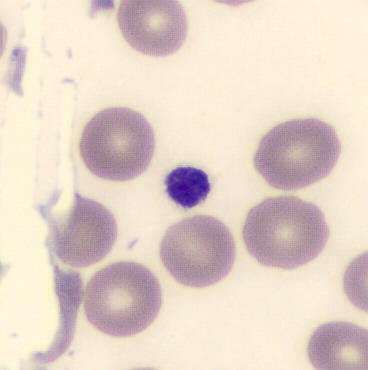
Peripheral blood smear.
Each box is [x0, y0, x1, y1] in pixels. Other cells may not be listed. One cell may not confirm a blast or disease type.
Giant platelet: [144, 149, 221, 209]